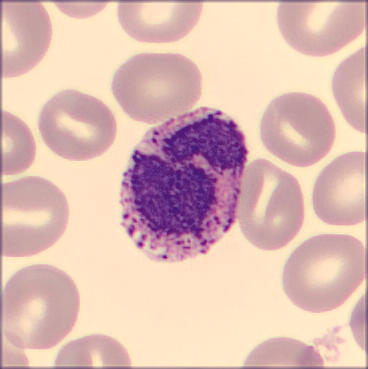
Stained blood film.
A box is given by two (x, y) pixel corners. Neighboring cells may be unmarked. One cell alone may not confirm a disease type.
Basophil: (117, 102)-(248, 265)